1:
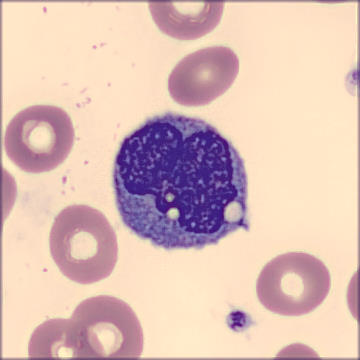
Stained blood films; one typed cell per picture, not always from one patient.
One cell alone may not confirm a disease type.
Monocyte.
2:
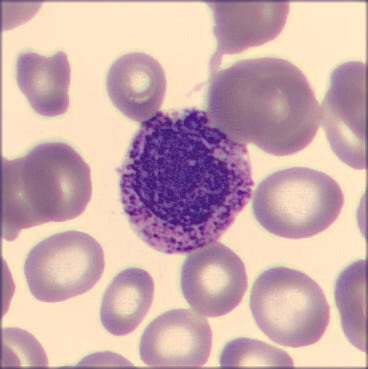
Basophil.
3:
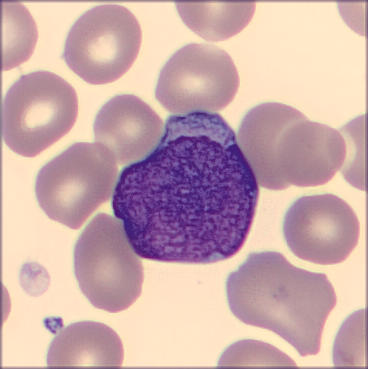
Myeloblast.
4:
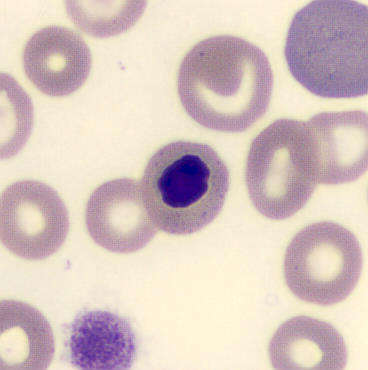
Erythroblast.
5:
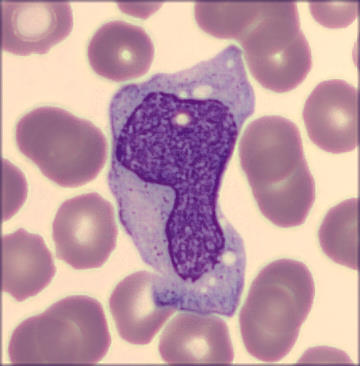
Monocyte.
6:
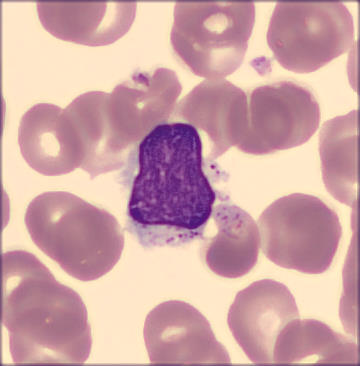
Large granular lymphocyte.